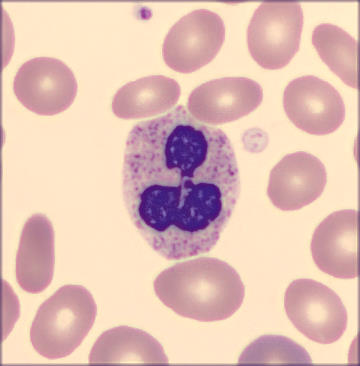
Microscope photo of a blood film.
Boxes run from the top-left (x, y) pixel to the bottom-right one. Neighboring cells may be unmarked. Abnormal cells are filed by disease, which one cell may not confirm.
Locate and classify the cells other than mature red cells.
Neutrophil: (119, 103) to (241, 258)